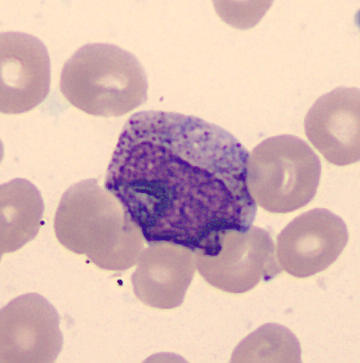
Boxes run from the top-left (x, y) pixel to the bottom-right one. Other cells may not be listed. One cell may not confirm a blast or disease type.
Blood smear, cell morphology.
(102, 109) to (254, 258): myelocyte